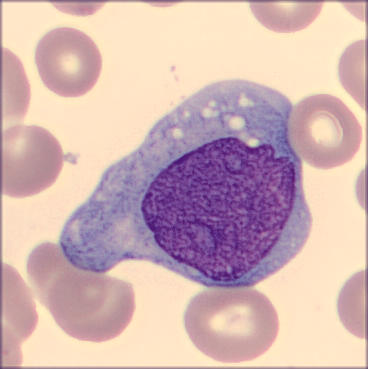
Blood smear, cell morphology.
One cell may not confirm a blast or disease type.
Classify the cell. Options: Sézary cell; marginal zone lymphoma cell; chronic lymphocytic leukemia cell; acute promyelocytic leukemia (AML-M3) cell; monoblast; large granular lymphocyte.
Monoblast.